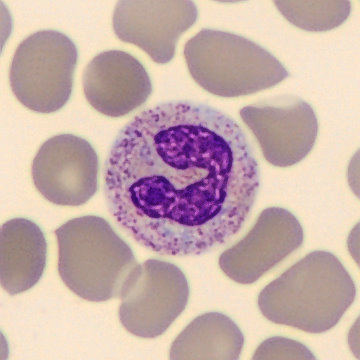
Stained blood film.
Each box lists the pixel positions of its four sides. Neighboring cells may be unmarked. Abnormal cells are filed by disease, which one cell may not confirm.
left=102, top=97, right=261, bottom=257: neutrophil